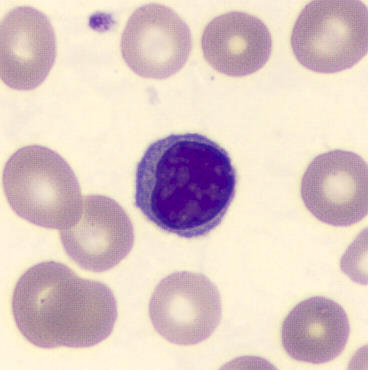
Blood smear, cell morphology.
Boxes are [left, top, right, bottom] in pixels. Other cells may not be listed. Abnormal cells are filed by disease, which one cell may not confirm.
Lymphocyte: [132, 128, 239, 239]